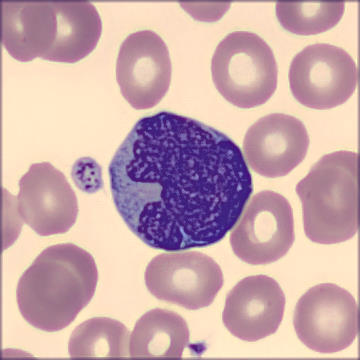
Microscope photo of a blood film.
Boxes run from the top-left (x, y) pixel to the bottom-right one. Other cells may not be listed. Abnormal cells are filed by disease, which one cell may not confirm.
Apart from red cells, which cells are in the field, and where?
Undifferentiated blast: (107, 109) to (254, 253)